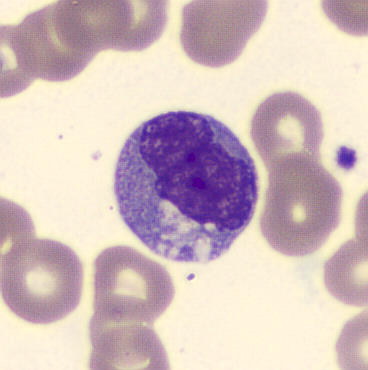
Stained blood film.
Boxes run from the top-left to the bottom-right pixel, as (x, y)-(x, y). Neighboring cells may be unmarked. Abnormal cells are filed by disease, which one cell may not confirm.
Monocyte: (111, 107)-(262, 266)